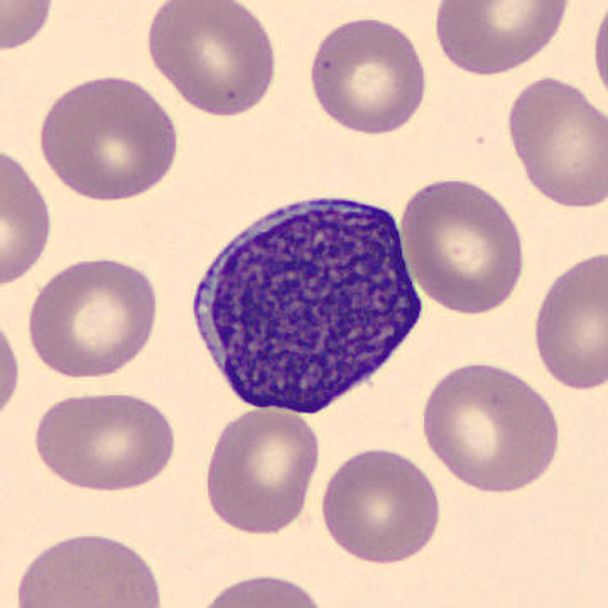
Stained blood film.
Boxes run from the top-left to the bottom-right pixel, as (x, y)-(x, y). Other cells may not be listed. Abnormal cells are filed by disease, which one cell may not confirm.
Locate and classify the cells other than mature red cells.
Undifferentiated blast: (192, 193)-(425, 417)